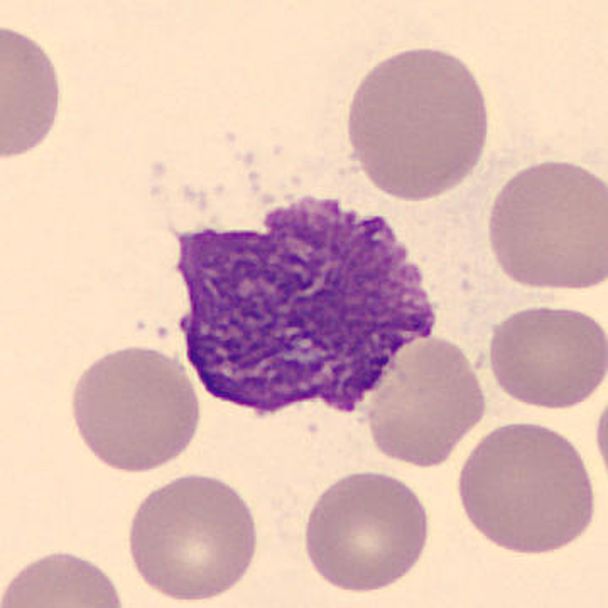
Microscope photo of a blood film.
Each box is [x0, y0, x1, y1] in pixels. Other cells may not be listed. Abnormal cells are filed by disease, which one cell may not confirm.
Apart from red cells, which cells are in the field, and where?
Lysed cell: [175, 195, 434, 419]